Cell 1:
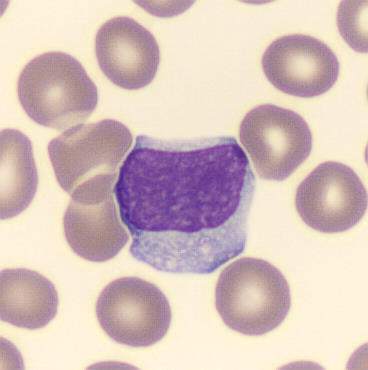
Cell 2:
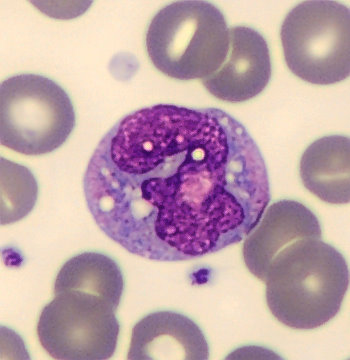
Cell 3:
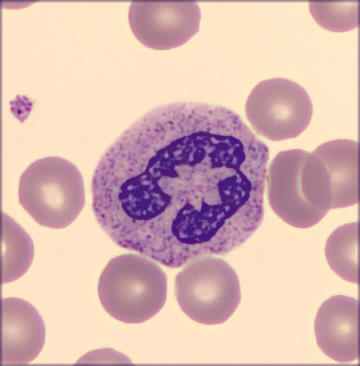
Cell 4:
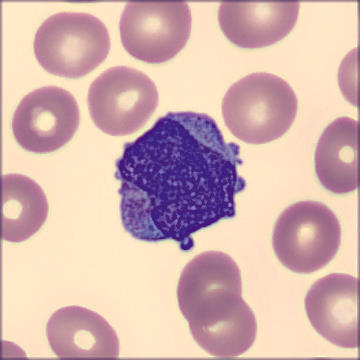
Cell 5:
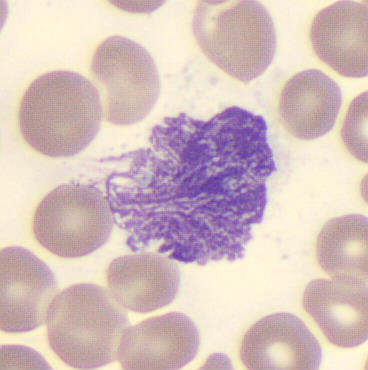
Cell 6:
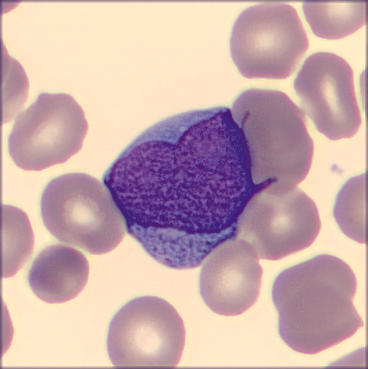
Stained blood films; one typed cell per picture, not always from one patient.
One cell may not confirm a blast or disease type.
Cell 1: hyperbasophilic/activated lymphocyte
Cell 2: monocyte
Cell 3: neutrophil
Cell 4: acute promyelocytic leukemia (AML-M3) cell
Cell 5: lysed cell
Cell 6: myeloblast